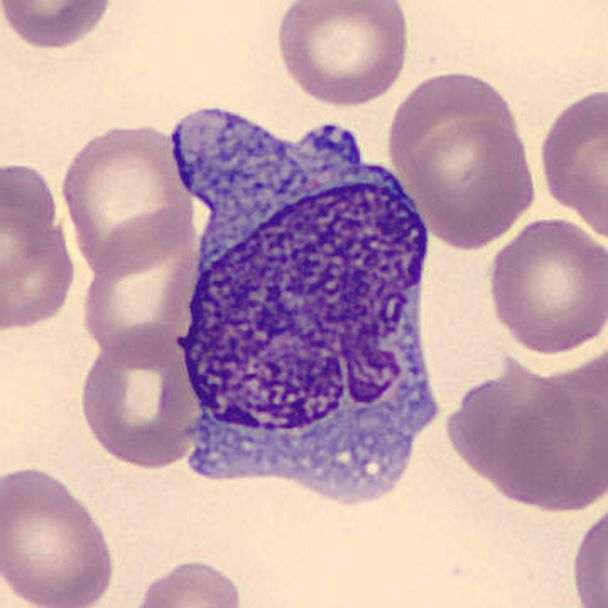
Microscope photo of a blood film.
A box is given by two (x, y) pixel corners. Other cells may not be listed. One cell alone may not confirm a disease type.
Monoblast: (169, 105)-(447, 508)